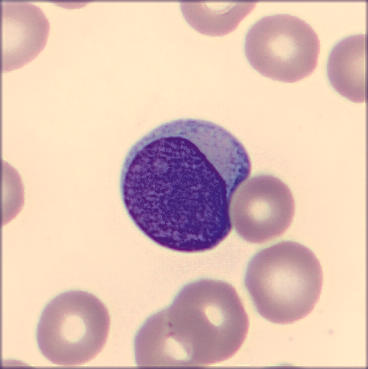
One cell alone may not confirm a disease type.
Blood smear, cell morphology.
Classified as a myeloblast.